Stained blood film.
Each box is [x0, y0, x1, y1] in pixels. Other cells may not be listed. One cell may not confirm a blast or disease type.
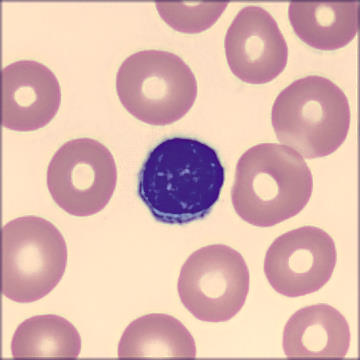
Chronic lymphocytic leukemia cell: [137, 132, 225, 226]